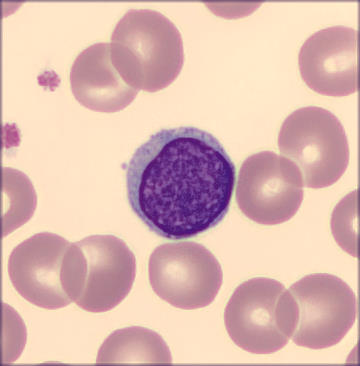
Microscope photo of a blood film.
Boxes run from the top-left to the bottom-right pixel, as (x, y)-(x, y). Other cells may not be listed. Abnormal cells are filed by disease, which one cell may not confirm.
Lymphocyte: (124, 124)-(237, 241)